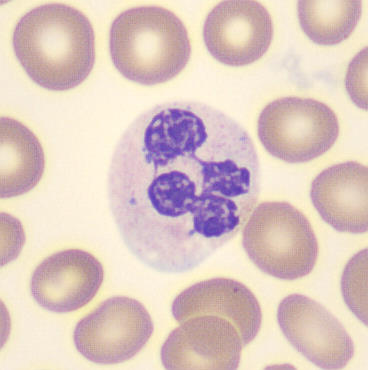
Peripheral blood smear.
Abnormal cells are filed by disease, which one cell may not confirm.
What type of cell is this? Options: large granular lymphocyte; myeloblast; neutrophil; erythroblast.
The cell is a neutrophil.